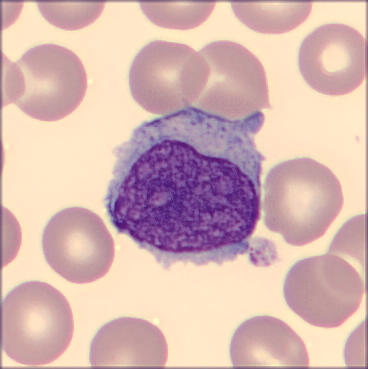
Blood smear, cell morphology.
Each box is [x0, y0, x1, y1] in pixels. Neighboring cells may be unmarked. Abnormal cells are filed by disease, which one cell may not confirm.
[104, 106, 264, 268]: marginal zone lymphoma cell